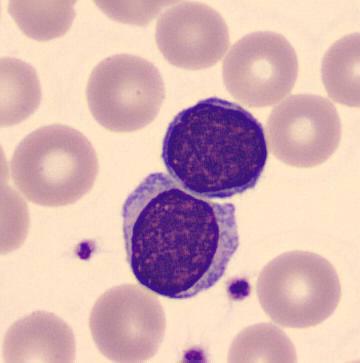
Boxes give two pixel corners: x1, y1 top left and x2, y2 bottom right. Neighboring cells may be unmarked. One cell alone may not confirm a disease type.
Microscope photo of a blood film.
Chronic lymphocytic leukemia cell: x1=121 y1=171 x2=238 y2=300
Chronic lymphocytic leukemia cell: x1=160 y1=95 x2=268 y2=201